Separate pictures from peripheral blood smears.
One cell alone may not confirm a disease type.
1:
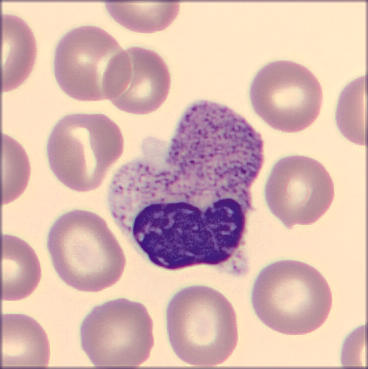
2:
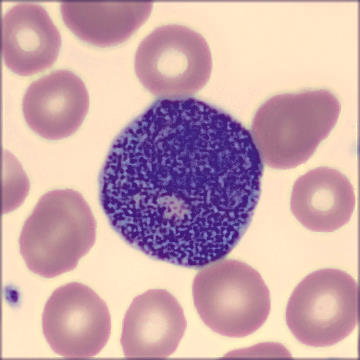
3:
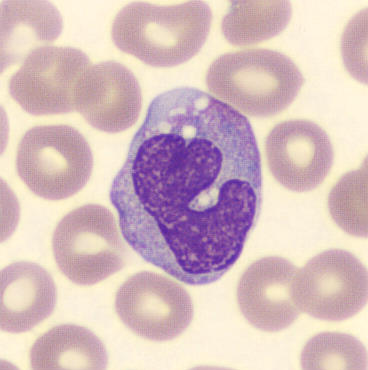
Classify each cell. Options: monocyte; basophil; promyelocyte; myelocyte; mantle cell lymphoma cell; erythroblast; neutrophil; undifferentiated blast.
1: neutrophil
2: promyelocyte
3: monocyte